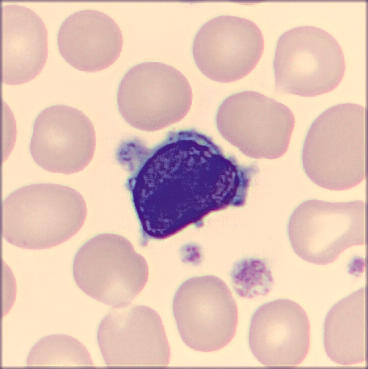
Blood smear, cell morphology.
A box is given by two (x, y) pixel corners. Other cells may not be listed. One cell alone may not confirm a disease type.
(125, 125)-(250, 240): Sézary cell